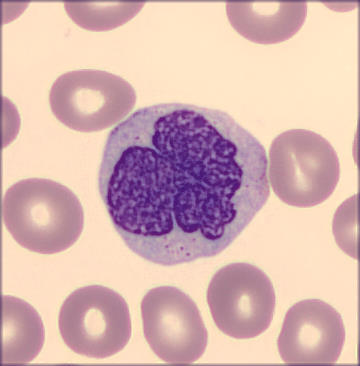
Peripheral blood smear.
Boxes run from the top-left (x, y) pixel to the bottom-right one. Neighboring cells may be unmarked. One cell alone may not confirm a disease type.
Monocyte: (95, 99) to (270, 268)